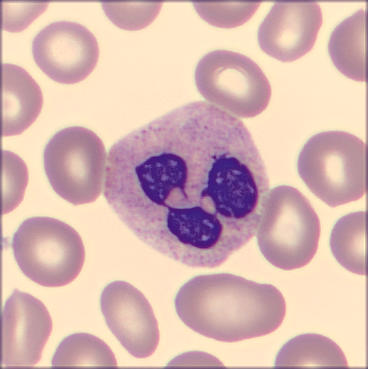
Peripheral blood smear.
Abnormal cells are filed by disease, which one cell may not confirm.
Neutrophil.